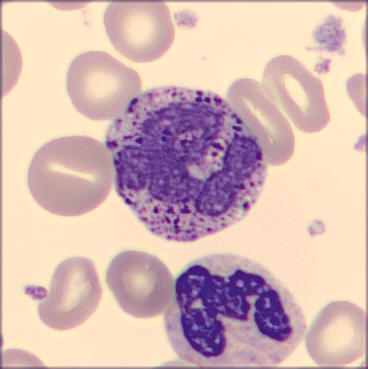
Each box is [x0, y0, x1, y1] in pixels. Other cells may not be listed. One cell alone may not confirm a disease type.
Stained blood film.
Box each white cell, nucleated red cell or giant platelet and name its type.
Basophil: [104, 83, 266, 243]
Neutrophil: [162, 248, 304, 368]